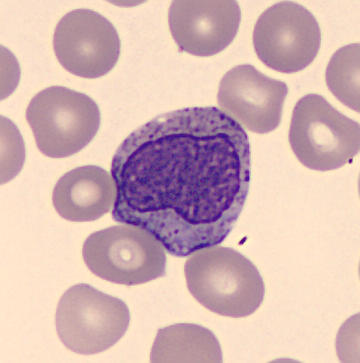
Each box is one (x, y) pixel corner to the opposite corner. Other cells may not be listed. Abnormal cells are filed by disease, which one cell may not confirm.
Microscope photo of a blood film.
(107, 103) to (252, 256): myelocyte